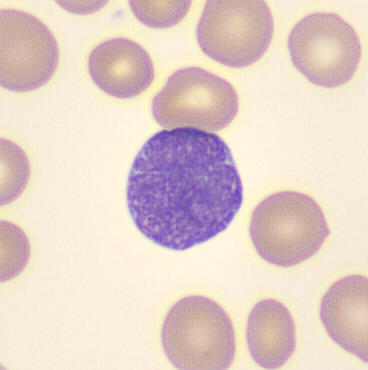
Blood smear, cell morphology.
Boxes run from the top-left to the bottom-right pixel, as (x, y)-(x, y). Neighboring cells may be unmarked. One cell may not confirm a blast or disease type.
Undifferentiated blast: (123, 124)-(247, 254)